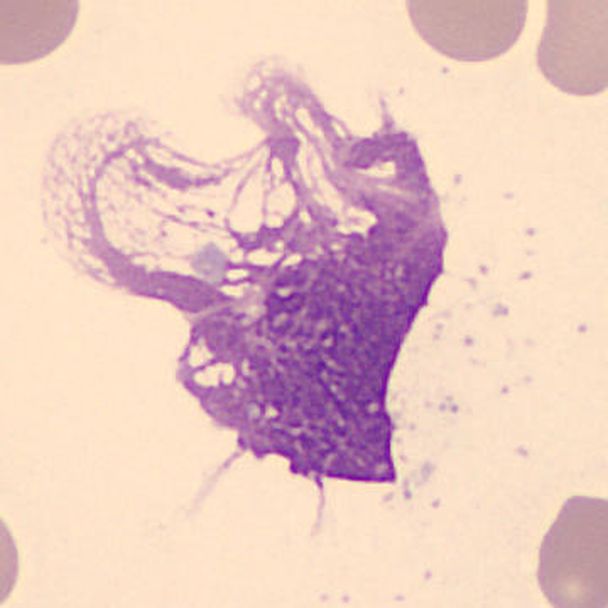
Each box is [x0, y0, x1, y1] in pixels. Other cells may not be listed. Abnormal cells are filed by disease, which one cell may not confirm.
Peripheral blood smear.
[44, 50, 452, 488]: lysed cell